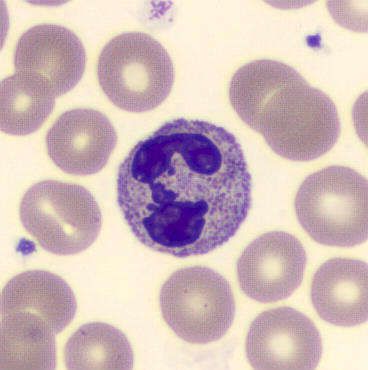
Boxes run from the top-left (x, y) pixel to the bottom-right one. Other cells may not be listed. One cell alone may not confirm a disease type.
Blood smear, cell morphology.
(113, 116) to (255, 261): neutrophil